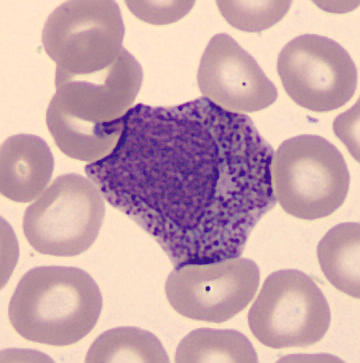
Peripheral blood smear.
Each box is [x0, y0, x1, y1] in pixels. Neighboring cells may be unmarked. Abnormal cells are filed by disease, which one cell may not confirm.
[82, 94, 279, 271]: promyelocyte